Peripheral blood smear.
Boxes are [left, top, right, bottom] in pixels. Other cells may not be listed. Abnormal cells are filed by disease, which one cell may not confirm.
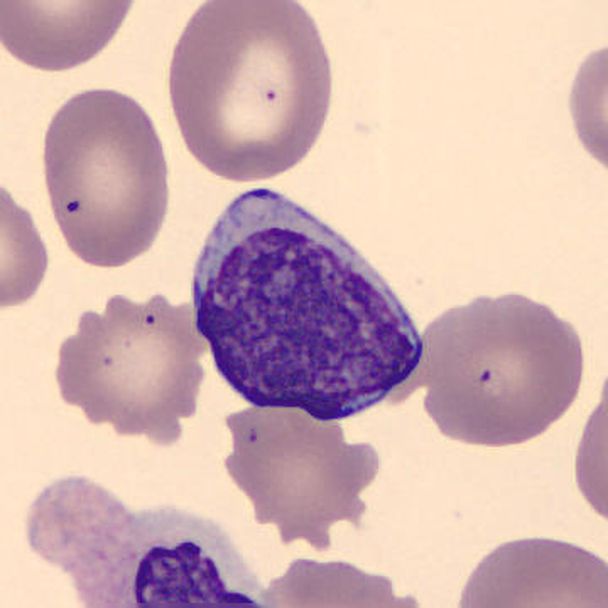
Lymphocyte: [188, 188, 425, 425]